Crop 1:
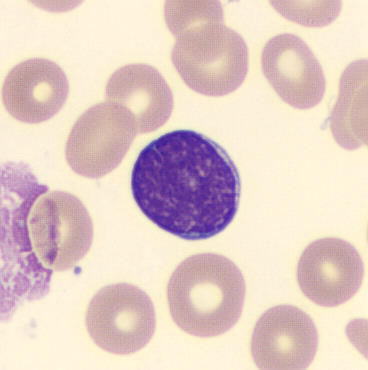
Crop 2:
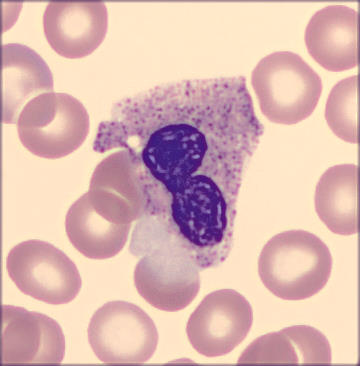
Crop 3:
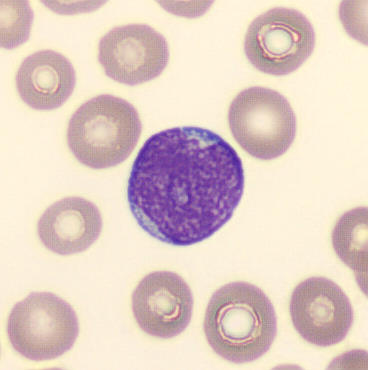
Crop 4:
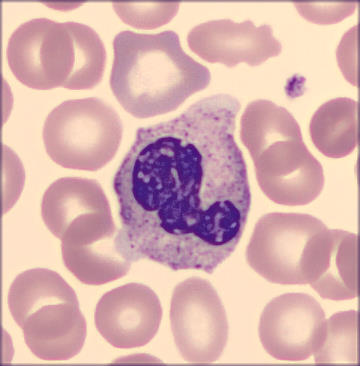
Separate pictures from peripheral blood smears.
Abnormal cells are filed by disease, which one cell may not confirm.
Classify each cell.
Crop 1: mantle cell lymphoma cell
Crop 2: neutrophil
Crop 3: lymphoblast
Crop 4: neutrophil